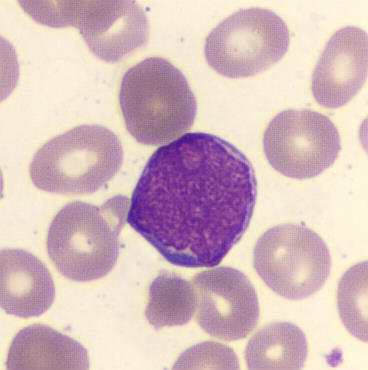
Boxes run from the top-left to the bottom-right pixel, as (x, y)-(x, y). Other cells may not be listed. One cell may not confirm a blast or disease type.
Microscope photo of a blood film.
Myeloblast: (125, 128)-(260, 268)